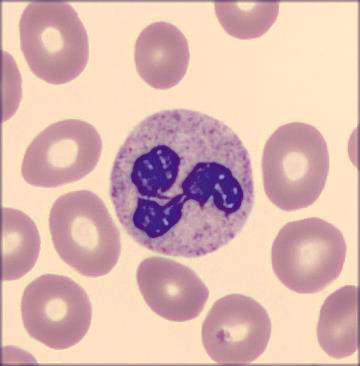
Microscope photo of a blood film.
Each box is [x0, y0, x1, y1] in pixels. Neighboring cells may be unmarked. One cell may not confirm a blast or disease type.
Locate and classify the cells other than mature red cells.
Neutrophil: [109, 105, 255, 258]